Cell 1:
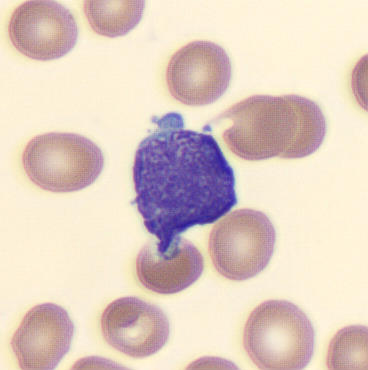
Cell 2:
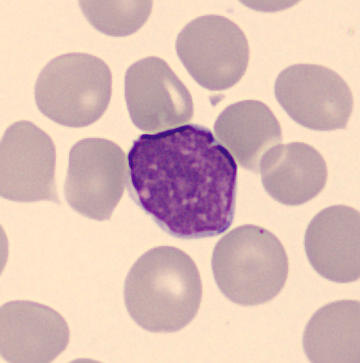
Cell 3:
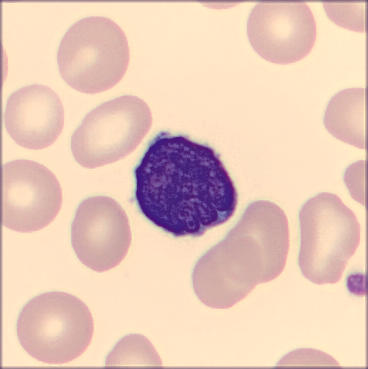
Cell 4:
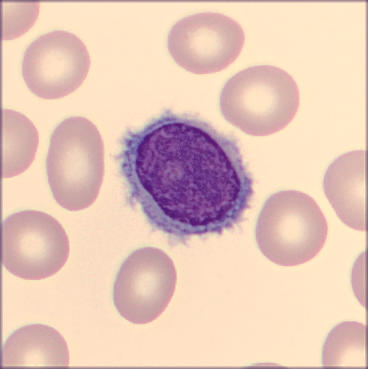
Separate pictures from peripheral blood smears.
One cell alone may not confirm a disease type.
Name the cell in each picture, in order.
Cell 1: lymphoblast
Cell 2: follicular lymphoma cell
Cell 3: lymphocyte
Cell 4: marginal zone lymphoma cell